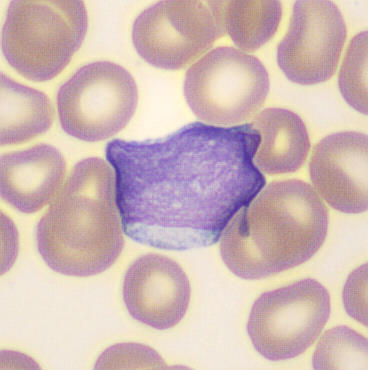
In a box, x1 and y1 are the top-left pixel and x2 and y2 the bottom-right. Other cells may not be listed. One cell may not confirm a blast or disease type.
Blood smear, cell morphology.
Undifferentiated blast: x1=104 y1=114 x2=269 y2=253